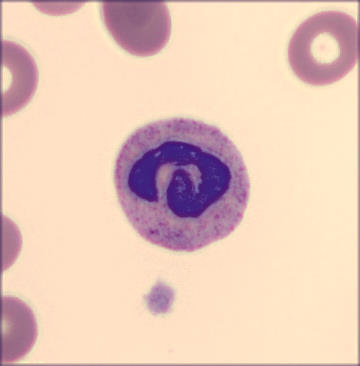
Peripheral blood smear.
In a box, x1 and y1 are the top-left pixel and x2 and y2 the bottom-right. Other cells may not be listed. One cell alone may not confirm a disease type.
x1=112 y1=115 x2=251 y2=255: neutrophil